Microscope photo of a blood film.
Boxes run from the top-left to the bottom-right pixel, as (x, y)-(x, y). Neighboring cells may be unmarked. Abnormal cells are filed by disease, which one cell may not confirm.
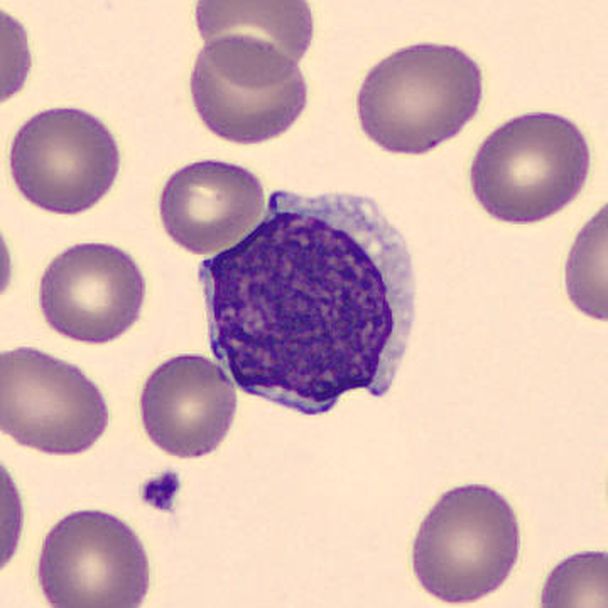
Marginal zone lymphoma cell: (199, 188)-(420, 418)